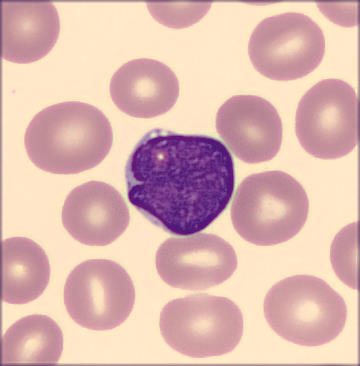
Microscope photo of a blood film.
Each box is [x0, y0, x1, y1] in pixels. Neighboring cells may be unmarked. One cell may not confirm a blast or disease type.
[124, 125, 235, 236]: follicular lymphoma cell